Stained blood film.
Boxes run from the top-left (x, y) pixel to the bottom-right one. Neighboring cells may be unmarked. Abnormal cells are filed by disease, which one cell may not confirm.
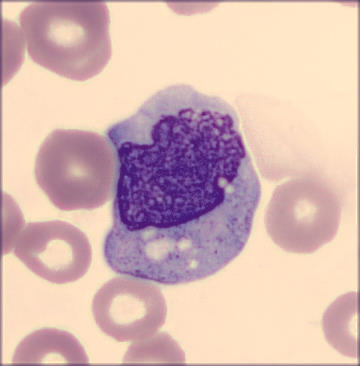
(98, 82) to (259, 289): monocyte